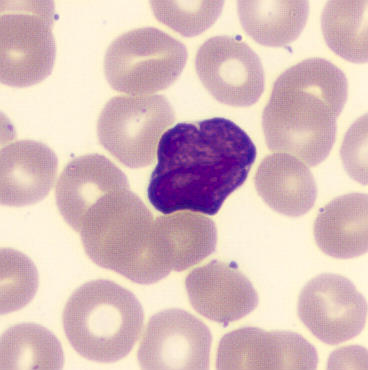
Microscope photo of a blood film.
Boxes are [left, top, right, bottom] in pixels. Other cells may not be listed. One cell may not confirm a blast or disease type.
Follicular lymphoma cell: [148, 115, 258, 217]